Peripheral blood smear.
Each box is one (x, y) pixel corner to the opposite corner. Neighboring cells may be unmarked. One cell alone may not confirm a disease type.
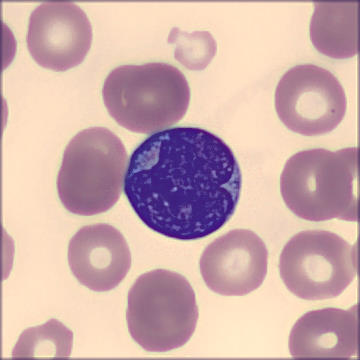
Undifferentiated blast: (123, 123) to (244, 242)